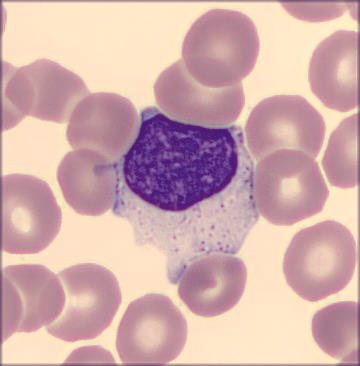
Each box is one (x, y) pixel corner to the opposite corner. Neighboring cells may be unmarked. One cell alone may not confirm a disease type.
Microscope photo of a blood film.
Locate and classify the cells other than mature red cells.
Large granular lymphocyte: (114, 106) to (257, 286)